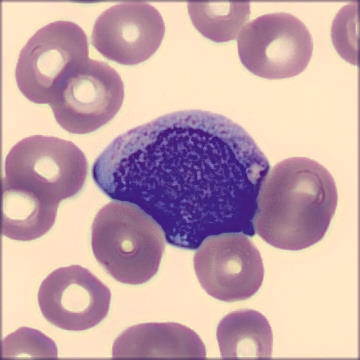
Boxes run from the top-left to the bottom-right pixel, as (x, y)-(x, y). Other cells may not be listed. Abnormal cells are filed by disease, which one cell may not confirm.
Microscope photo of a blood film.
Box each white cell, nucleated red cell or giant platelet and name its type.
Acute promyelocytic leukemia (AML-M3) cell: (91, 105)-(271, 250)